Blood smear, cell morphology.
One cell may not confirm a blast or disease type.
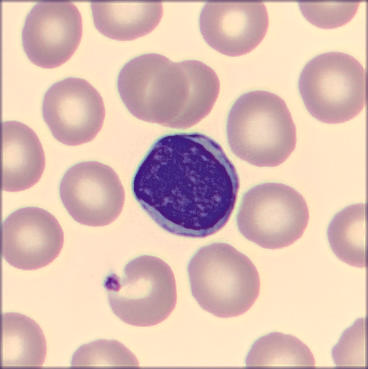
Cell type: chronic lymphocytic leukemia cell.